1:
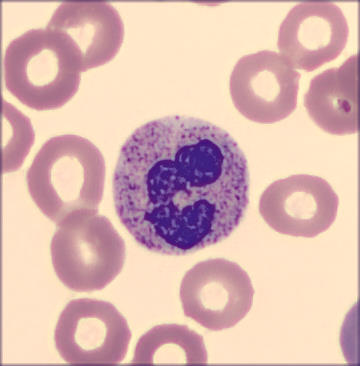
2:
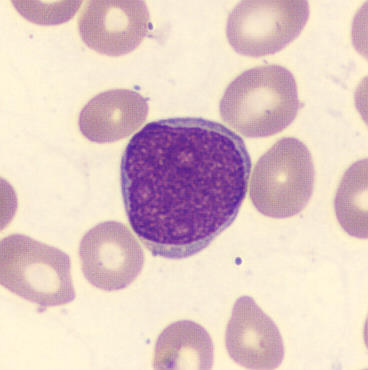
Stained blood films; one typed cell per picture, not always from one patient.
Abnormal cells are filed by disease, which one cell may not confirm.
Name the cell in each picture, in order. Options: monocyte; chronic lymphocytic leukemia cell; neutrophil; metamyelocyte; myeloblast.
1: neutrophil
2: myeloblast